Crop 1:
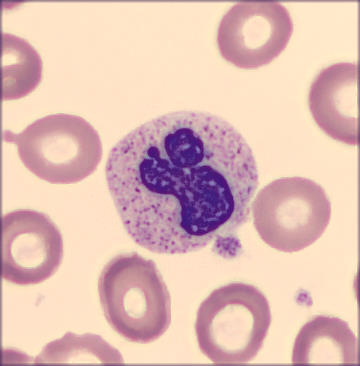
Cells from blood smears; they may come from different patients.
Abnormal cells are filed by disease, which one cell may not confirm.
Neutrophil.
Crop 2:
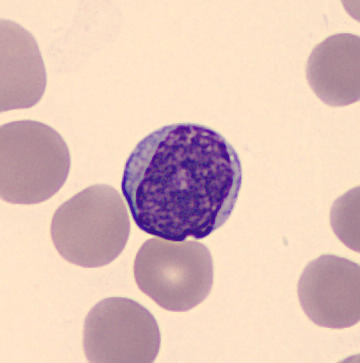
Chronic lymphocytic leukemia cell.
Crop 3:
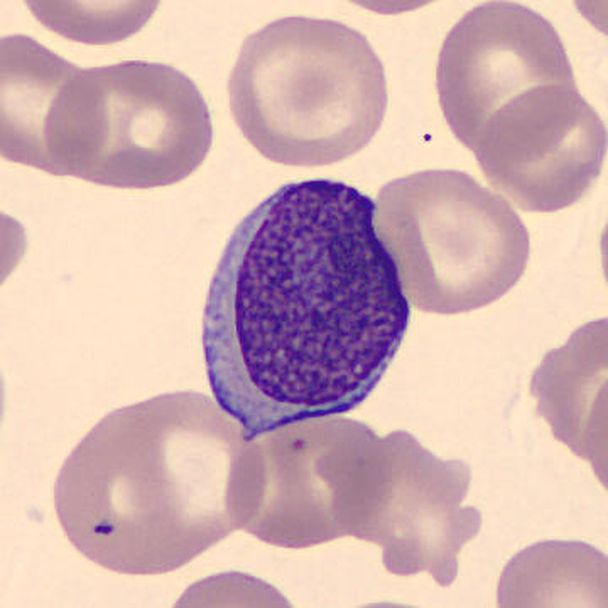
Myeloblast.
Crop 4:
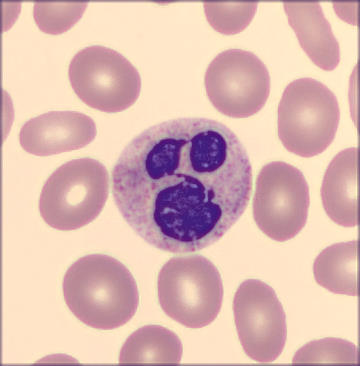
Neutrophil.